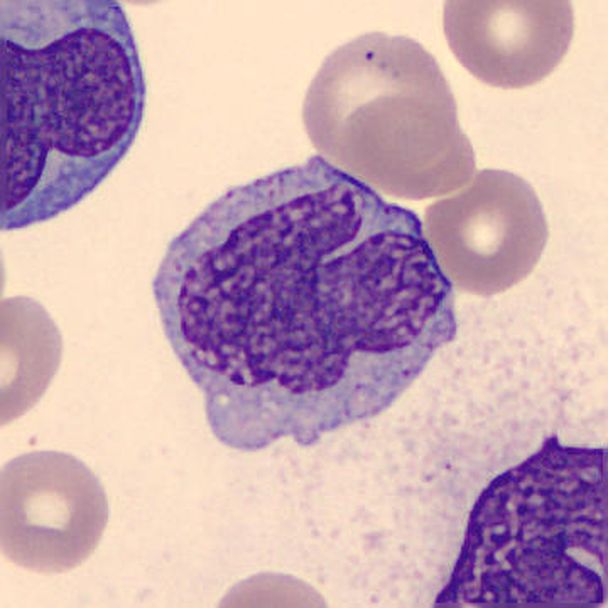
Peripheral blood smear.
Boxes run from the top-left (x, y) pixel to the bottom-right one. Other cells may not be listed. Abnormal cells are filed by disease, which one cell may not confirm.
Monoblast: (149, 151) to (461, 457)